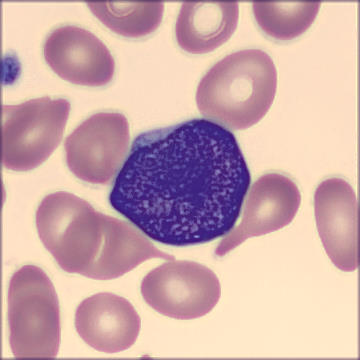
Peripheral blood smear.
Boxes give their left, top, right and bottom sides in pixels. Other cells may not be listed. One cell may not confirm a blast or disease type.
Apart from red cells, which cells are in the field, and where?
Undifferentiated blast: left=108, top=116, right=253, bottom=250